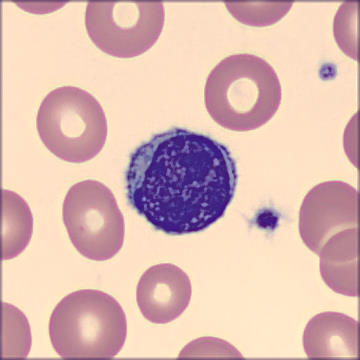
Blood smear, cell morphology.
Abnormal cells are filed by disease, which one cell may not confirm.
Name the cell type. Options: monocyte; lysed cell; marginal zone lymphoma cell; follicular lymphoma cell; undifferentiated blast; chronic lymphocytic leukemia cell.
Chronic lymphocytic leukemia cell.